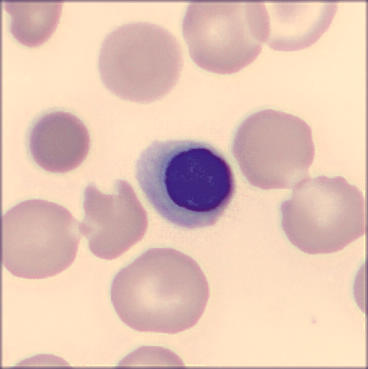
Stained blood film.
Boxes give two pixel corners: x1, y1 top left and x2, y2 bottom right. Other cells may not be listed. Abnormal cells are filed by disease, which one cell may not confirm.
Erythroblast: x1=135 y1=136 x2=235 y2=229